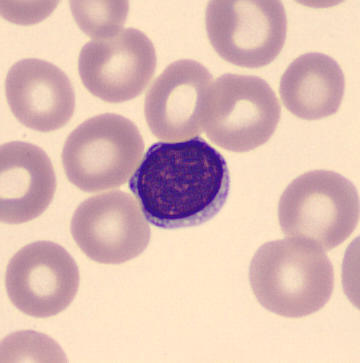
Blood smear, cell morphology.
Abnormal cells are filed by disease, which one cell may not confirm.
Chronic lymphocytic leukemia cell.